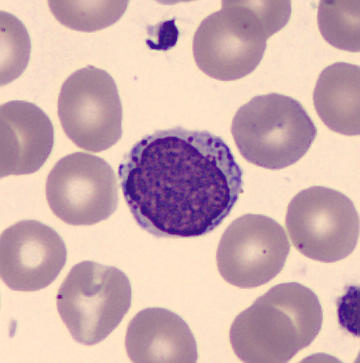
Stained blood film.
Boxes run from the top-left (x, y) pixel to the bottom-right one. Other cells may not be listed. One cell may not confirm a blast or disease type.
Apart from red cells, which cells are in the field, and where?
Large granular lymphocyte: (120, 124) to (243, 239)
Large granular lymphocyte: (334, 284) to (359, 338)